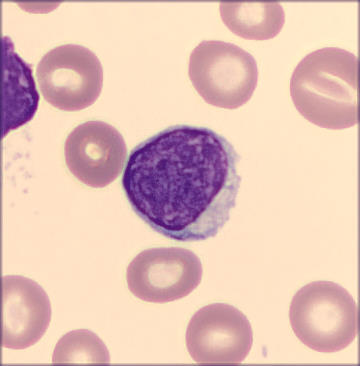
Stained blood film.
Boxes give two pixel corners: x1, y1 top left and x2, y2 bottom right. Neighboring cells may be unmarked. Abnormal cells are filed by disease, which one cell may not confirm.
Chronic lymphocytic leukemia cell: x1=0 y1=33 x2=39 y2=140
Chronic lymphocytic leukemia cell: x1=121 y1=122 x2=241 y2=243